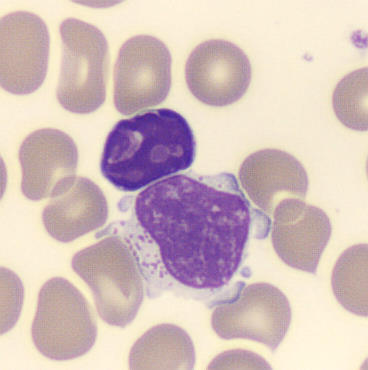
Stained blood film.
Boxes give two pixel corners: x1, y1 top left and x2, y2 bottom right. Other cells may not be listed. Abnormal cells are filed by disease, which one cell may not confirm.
x1=98 y1=107 x2=200 y2=191: large granular lymphocyte
x1=125 y1=169 x2=255 y2=304: large granular lymphocyte